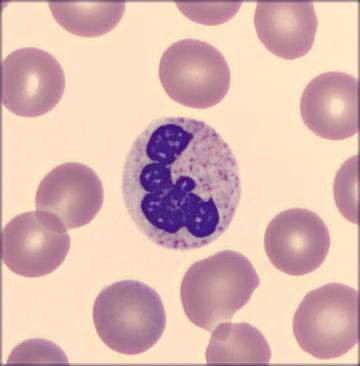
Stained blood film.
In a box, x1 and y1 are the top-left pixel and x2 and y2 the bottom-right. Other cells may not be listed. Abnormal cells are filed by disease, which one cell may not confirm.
Neutrophil: x1=120 y1=115 x2=242 y2=252